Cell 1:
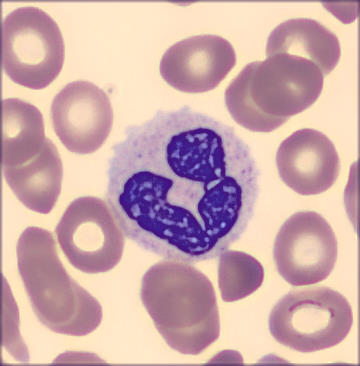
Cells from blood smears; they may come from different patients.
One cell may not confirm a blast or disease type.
Neutrophil.
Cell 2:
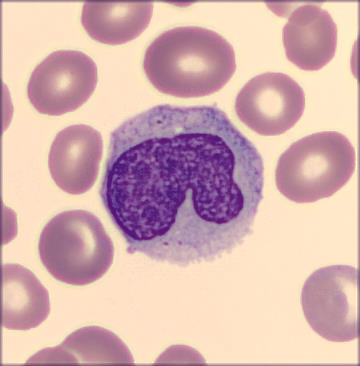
Monocyte.
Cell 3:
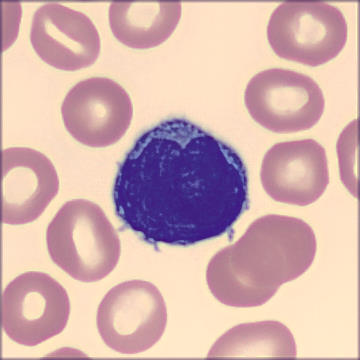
Sézary cell.
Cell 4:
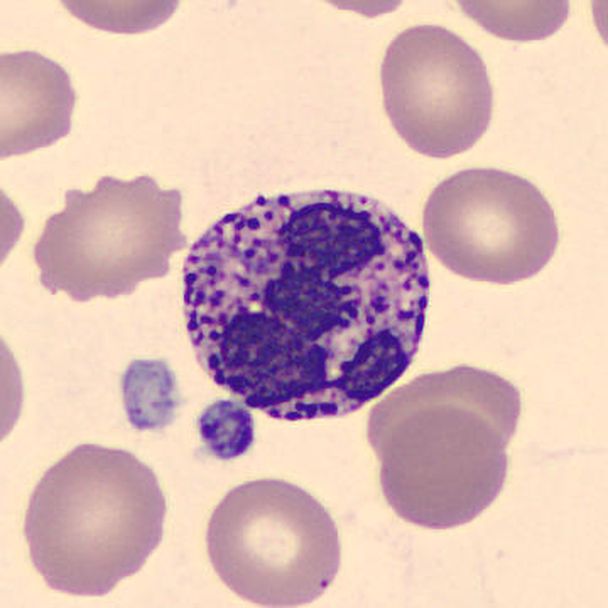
Basophil.